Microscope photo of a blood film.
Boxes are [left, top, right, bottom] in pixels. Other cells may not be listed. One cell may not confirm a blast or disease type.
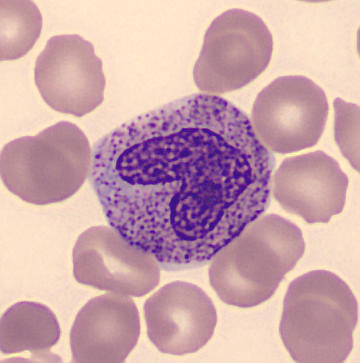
[88, 91, 274, 271]: metamyelocyte